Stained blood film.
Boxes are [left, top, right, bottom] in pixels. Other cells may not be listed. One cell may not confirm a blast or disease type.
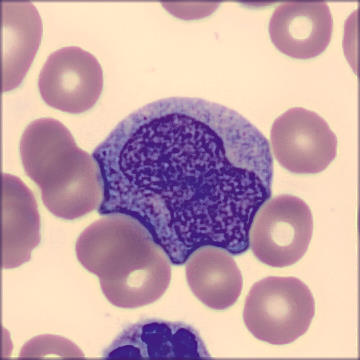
Acute promyelocytic leukemia (AML-M3) cell: [92, 95, 271, 266]